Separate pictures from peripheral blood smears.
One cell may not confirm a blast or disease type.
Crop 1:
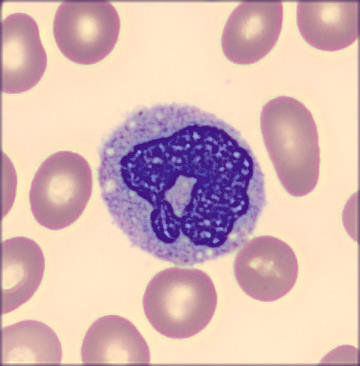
Monocyte.
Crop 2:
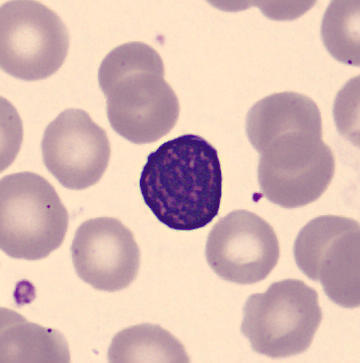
Lymphocyte.
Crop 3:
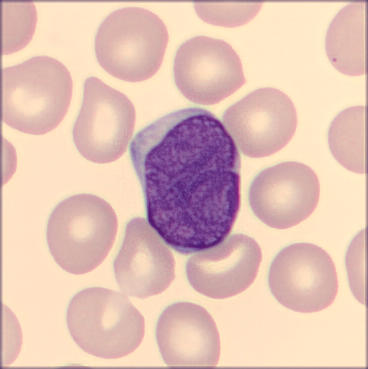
Sézary cell.
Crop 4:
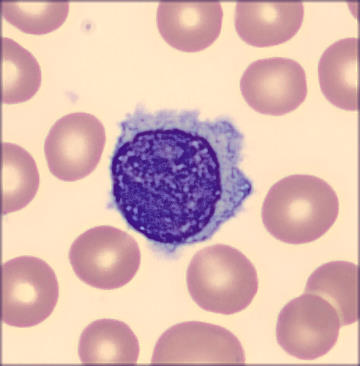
Marginal zone lymphoma cell.
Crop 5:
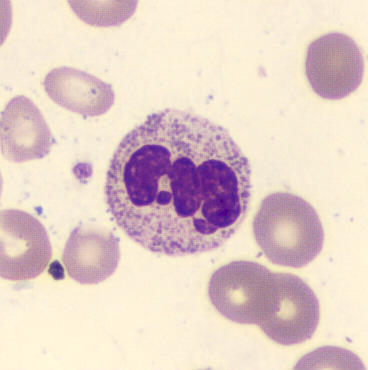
Neutrophil.
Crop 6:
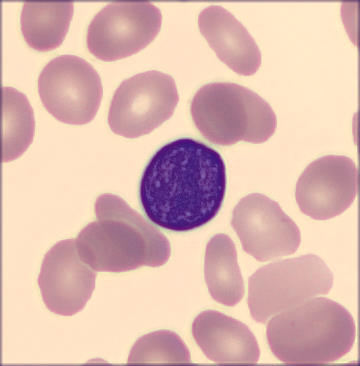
Lymphoblast.
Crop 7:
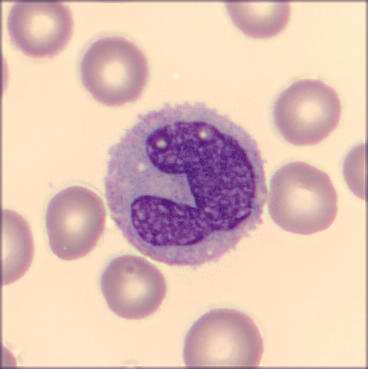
Monocyte.
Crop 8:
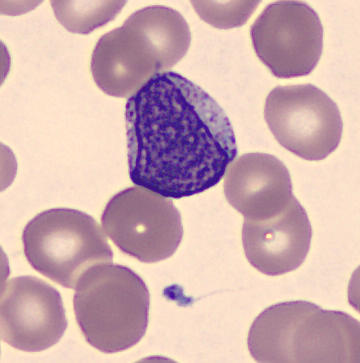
Myelocyte.